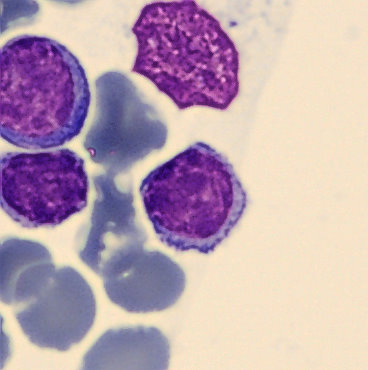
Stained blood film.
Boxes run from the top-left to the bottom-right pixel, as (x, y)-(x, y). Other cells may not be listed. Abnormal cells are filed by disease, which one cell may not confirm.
Chronic lymphocytic leukemia cell: (0, 33)-(92, 150)
Chronic lymphocytic leukemia cell: (0, 144)-(90, 231)
Chronic lymphocytic leukemia cell: (128, 0)-(287, 114)
Chronic lymphocytic leukemia cell: (138, 137)-(250, 256)
4 cells are marked: chronic lymphocytic leukemia cell (4).